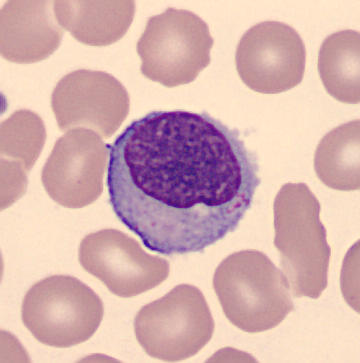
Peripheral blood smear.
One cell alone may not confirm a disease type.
This is a large granular lymphocyte.